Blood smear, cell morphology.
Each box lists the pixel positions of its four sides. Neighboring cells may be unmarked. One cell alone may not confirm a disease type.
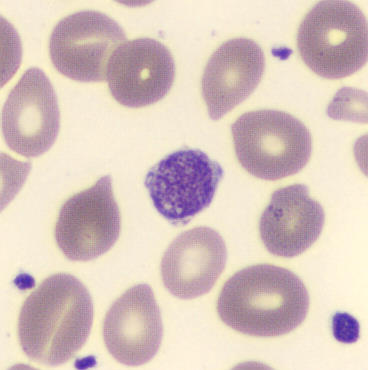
Giant platelet: left=142, top=145, right=224, bottom=228